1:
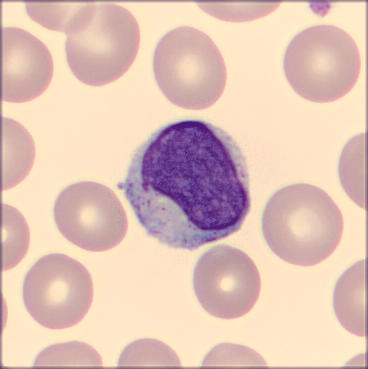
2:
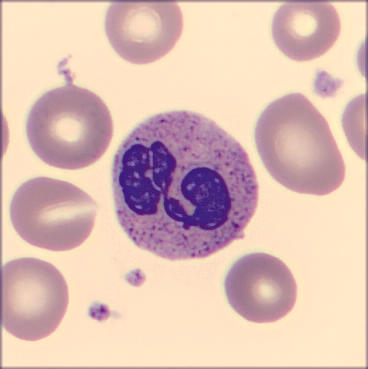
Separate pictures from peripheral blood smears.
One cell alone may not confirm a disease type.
1: large granular lymphocyte
2: neutrophil